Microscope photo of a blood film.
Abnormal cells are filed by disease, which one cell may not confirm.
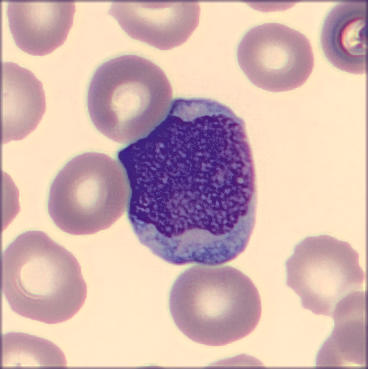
The cell is a myeloblast.